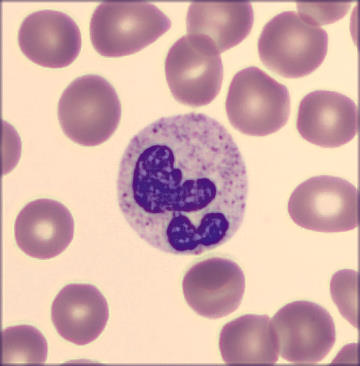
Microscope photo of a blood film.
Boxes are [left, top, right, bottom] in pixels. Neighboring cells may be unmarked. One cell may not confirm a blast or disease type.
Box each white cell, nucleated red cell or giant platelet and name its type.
Neutrophil: [115, 111, 252, 259]